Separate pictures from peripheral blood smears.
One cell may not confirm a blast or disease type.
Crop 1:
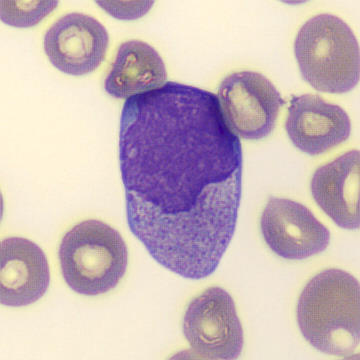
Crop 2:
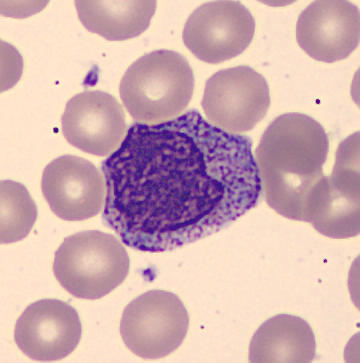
Crop 1: acute promyelocytic leukemia (AML-M3) cell
Crop 2: myelocyte